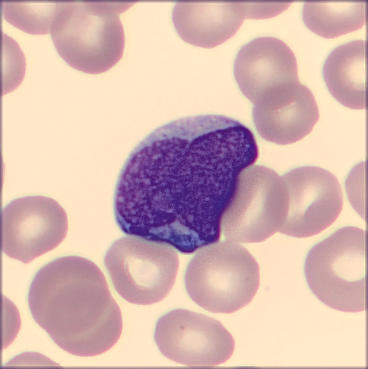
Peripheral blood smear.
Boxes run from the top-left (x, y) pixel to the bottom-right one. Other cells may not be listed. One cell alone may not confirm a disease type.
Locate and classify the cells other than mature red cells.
Lymphoblast: (113, 112) to (258, 254)